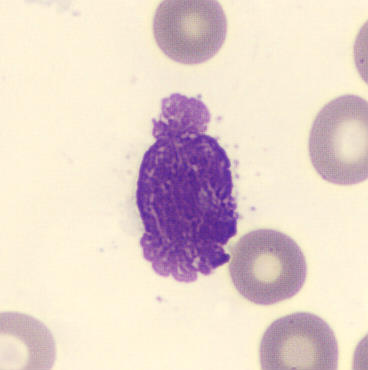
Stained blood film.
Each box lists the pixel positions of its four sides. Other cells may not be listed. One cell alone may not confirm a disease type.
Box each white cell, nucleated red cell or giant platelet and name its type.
Lysed cell: left=131, top=94, right=241, bottom=283